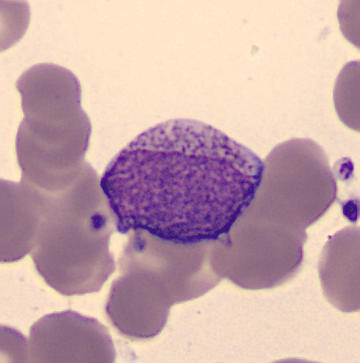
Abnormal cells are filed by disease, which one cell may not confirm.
Microscope photo of a blood film.
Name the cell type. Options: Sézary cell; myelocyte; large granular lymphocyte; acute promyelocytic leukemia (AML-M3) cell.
Myelocyte.